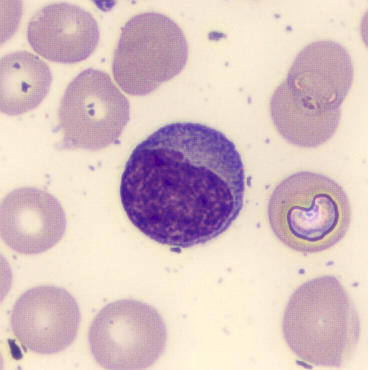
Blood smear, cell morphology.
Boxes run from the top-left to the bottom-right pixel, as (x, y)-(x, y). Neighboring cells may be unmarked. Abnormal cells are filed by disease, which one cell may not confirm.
(117, 119)-(249, 252): lymphoblast